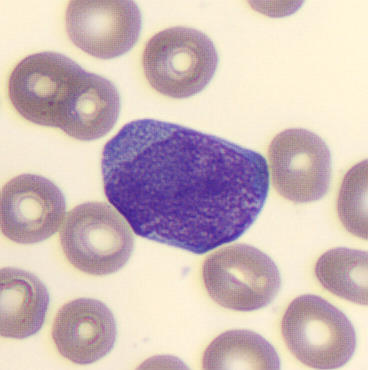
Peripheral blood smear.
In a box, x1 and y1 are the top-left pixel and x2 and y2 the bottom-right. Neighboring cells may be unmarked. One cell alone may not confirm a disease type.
Myeloblast: x1=97 y1=115 x2=274 y2=256